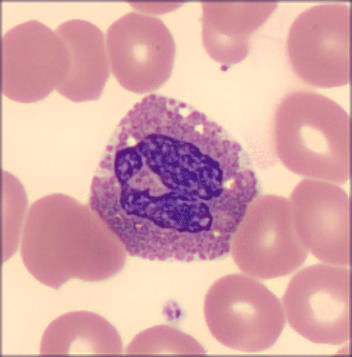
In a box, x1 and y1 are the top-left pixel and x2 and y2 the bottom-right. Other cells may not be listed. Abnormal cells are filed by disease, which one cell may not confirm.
Peripheral blood smear.
x1=89 y1=94 x2=257 y2=265: eosinophil